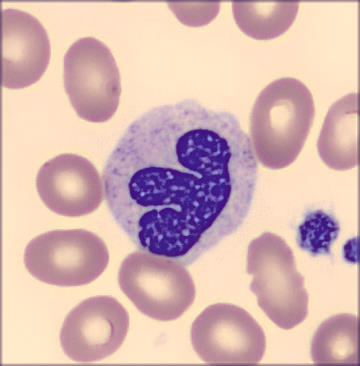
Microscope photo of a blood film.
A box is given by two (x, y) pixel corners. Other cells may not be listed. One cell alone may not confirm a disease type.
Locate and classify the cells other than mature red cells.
Neutrophil: (101, 98)-(257, 266)